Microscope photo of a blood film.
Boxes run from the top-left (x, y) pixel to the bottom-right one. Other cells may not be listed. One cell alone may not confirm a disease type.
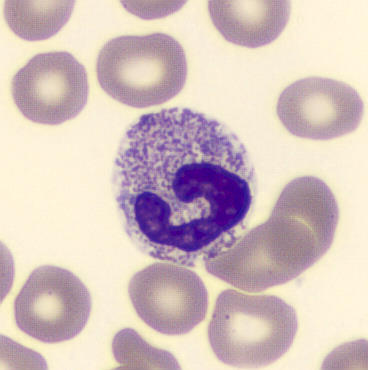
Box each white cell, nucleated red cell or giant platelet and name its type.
Neutrophil: (108, 104) to (256, 267)